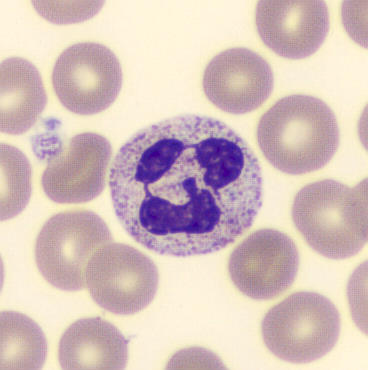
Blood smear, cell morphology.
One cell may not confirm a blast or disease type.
The cell is a neutrophil.